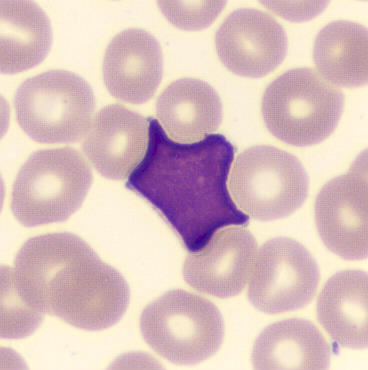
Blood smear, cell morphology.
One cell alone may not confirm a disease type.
Follicular lymphoma cell.